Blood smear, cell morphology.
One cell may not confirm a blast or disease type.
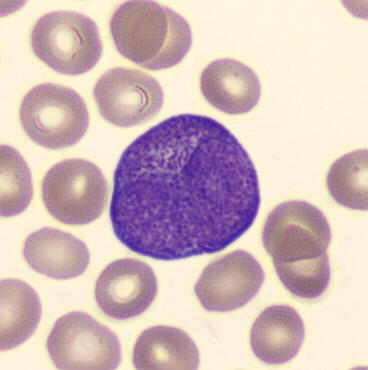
Classified as an acute promyelocytic leukemia (AML-M3) cell.